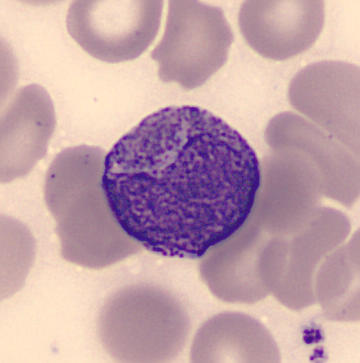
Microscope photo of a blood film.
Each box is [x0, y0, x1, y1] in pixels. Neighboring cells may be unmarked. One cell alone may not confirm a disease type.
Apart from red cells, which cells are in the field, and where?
Promyelocyte: [102, 103, 263, 259]